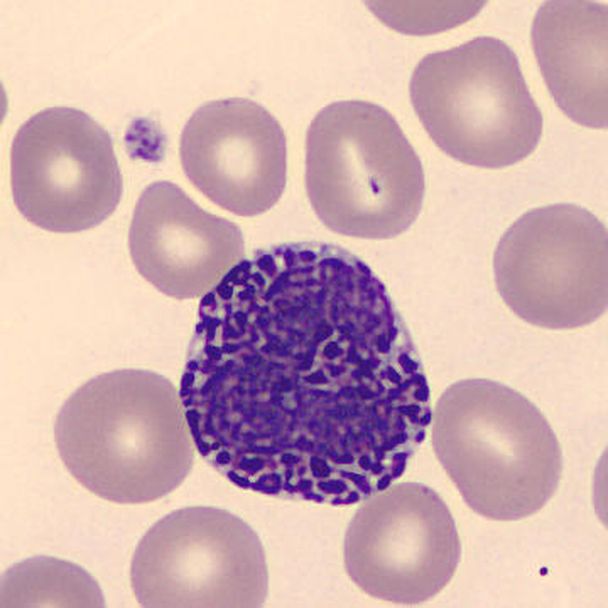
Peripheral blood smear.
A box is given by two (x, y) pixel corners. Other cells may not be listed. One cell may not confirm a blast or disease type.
Basophil: (175, 239)-(432, 506)